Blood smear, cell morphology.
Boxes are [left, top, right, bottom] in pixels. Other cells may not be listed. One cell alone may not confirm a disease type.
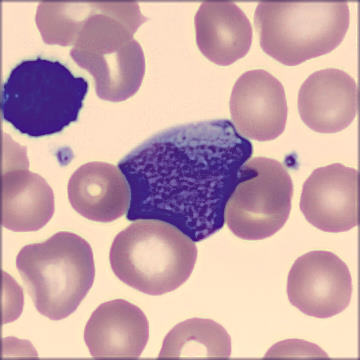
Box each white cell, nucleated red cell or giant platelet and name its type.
Lymphocyte: [3, 59, 93, 123]
Lymphoblast: [119, 118, 253, 242]